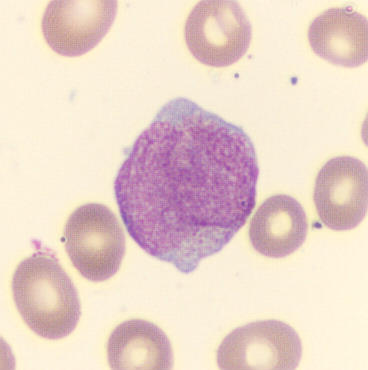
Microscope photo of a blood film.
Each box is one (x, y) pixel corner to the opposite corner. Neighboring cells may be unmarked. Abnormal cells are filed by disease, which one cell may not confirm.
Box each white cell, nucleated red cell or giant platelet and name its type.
Acute promyelocytic leukemia (AML-M3) cell: (111, 98) to (262, 275)